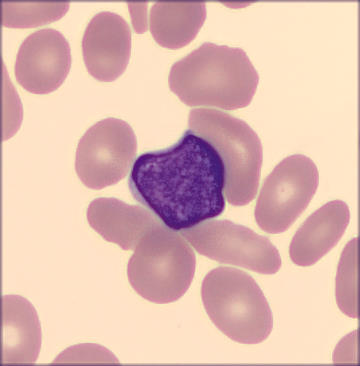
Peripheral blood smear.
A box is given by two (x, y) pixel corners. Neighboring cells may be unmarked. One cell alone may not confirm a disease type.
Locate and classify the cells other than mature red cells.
Lymphoblast: (128, 127)-(225, 230)